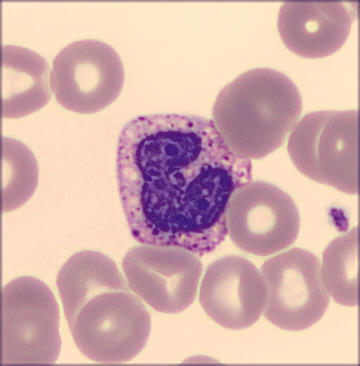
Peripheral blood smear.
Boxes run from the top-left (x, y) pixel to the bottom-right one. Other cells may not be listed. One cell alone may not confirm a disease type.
(113, 111) to (236, 257): basophil